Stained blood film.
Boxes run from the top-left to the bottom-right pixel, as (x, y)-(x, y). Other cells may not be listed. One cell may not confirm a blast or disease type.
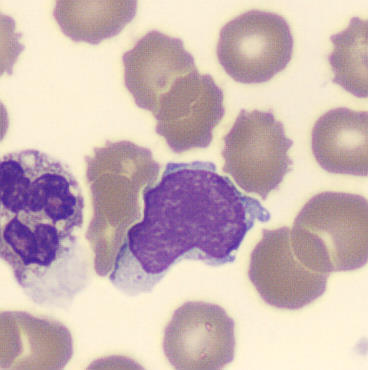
(114, 158)-(263, 287): large granular lymphocyte